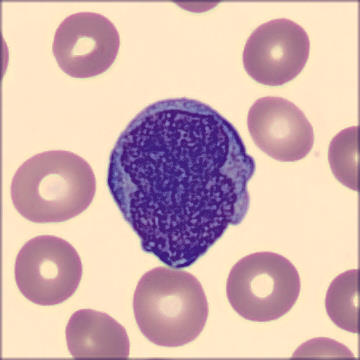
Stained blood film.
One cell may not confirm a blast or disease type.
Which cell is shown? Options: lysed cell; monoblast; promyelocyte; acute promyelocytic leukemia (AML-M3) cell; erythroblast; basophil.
Acute promyelocytic leukemia (AML-M3) cell.